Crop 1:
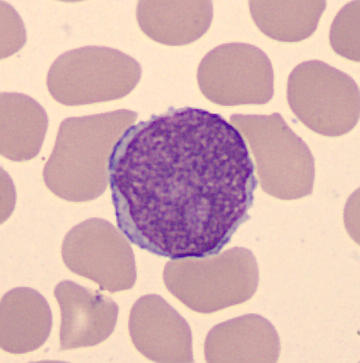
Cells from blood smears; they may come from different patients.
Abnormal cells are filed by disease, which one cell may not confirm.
Mantle cell lymphoma cell.
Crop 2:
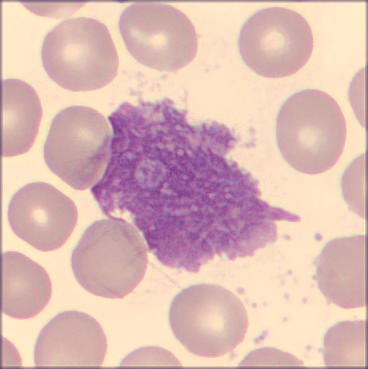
Lysed cell.